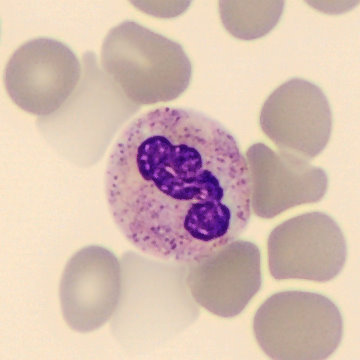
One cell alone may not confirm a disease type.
Peripheral blood smear.
Neutrophil.